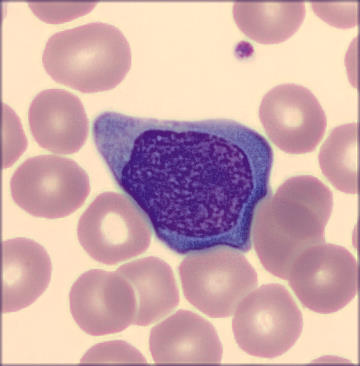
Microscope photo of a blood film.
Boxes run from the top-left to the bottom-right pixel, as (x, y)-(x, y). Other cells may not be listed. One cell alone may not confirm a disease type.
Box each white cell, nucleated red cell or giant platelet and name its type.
Hyperbasophilic/activated lymphocyte: (92, 110)-(275, 255)